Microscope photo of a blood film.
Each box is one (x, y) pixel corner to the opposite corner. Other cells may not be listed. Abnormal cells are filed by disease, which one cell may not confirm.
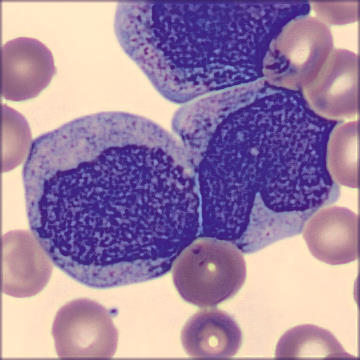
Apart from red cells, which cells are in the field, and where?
3 cells are marked: acute promyelocytic leukemia (AML-M3) cell (2) and monocyte (1).
Acute promyelocytic leukemia (AML-M3) cell: (20, 109) to (204, 290)
Monocyte: (79, 0) to (302, 94)
Acute promyelocytic leukemia (AML-M3) cell: (169, 77) to (343, 254)